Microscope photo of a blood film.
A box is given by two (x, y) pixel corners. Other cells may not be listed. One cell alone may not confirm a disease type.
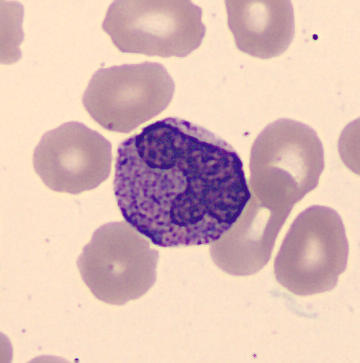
Metamyelocyte: (110, 116)-(249, 248)